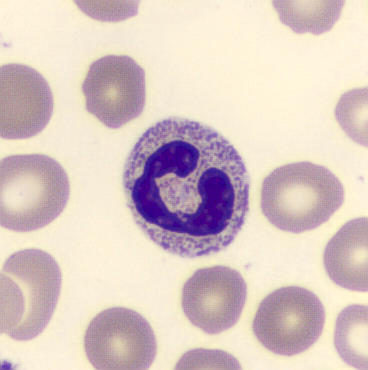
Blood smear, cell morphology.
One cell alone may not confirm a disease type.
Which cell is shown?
This is a neutrophil.